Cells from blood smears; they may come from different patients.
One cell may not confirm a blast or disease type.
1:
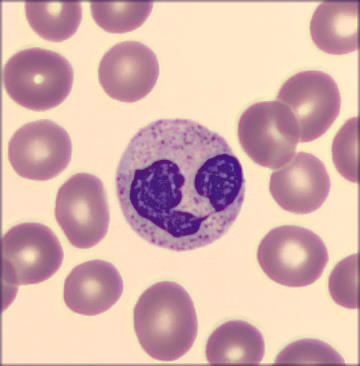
Neutrophil.
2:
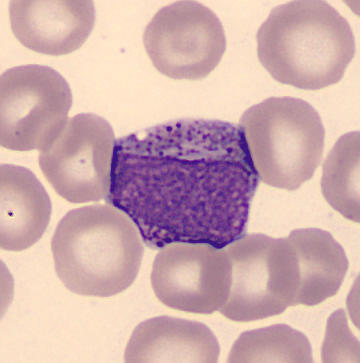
Large granular lymphocyte.